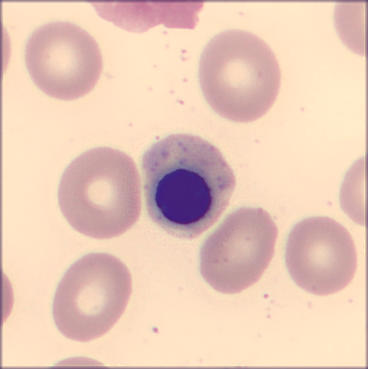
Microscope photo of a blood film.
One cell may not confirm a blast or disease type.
Erythroblast.